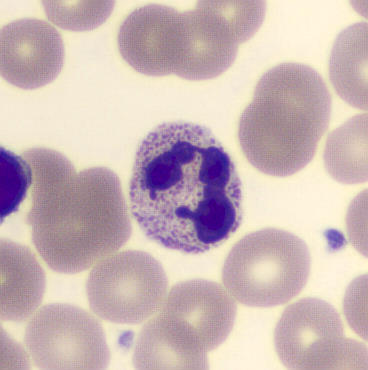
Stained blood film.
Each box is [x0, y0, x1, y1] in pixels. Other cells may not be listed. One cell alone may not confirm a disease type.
[128, 118, 244, 255]: neutrophil